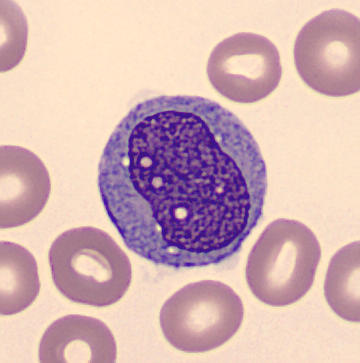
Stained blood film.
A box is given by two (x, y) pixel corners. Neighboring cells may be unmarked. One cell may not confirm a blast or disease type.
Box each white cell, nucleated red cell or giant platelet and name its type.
Monoblast: (94, 91)-(270, 272)